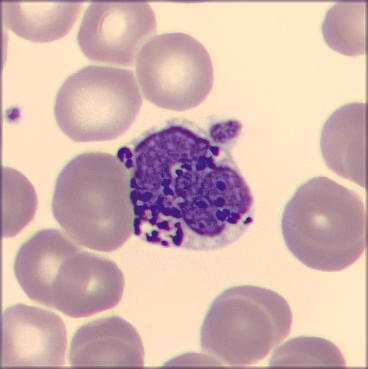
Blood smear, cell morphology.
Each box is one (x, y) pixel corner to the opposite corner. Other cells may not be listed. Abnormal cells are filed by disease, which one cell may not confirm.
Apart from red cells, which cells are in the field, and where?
Basophil: (123, 116) to (254, 254)